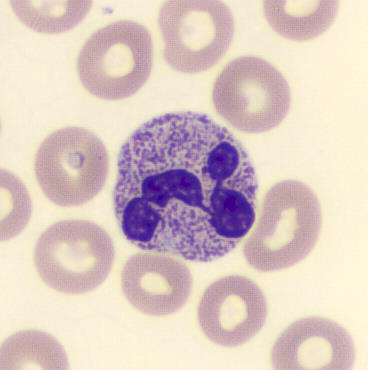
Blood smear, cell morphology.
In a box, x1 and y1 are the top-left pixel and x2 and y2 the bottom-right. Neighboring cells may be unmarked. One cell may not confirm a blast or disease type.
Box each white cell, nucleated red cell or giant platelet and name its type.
Neutrophil: x1=110 y1=108 x2=262 y2=264